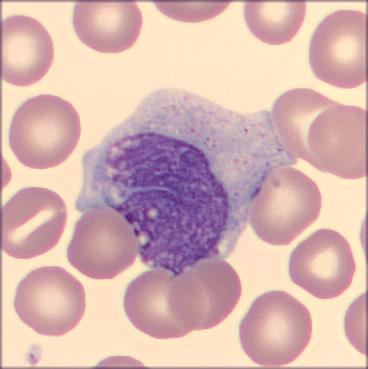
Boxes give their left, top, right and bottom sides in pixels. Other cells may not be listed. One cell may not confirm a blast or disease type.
Peripheral blood smear.
Monocyte: left=78, top=87, right=279, bottom=277